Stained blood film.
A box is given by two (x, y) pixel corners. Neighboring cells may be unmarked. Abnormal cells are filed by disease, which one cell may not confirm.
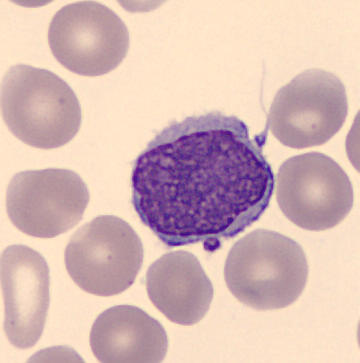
Mantle cell lymphoma cell: (129, 110)-(272, 250)